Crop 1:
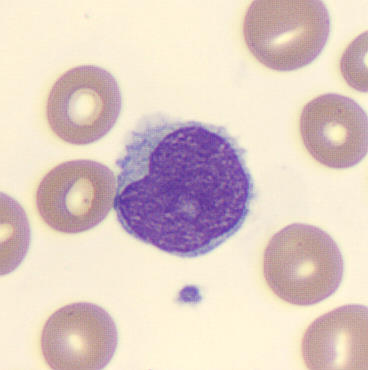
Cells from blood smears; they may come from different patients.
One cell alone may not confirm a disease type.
Mantle cell lymphoma cell.
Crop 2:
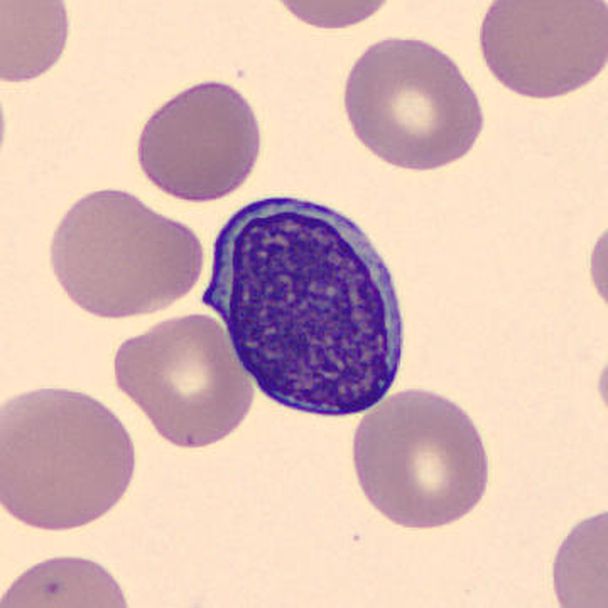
Lymphocyte.
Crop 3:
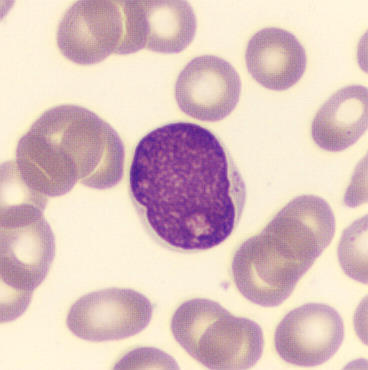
Lymphoblast.